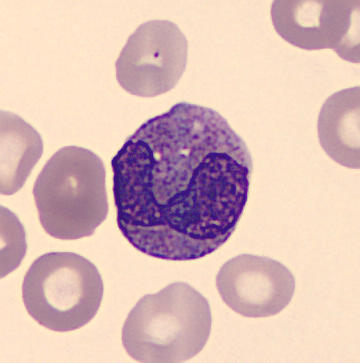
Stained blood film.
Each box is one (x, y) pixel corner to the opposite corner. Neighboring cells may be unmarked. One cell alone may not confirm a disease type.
(109, 102) to (253, 264): metamyelocyte